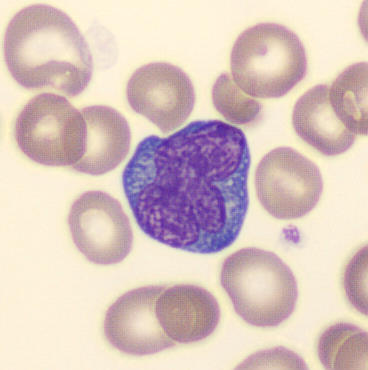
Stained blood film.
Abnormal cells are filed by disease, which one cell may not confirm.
Hyperbasophilic/activated lymphocyte.